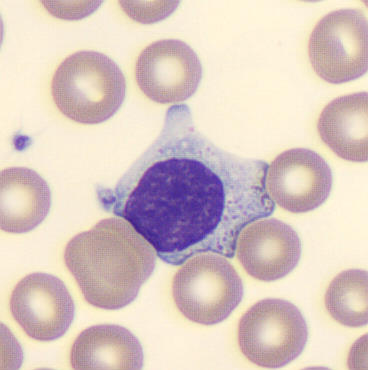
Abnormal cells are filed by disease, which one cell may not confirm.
Microscope photo of a blood film.
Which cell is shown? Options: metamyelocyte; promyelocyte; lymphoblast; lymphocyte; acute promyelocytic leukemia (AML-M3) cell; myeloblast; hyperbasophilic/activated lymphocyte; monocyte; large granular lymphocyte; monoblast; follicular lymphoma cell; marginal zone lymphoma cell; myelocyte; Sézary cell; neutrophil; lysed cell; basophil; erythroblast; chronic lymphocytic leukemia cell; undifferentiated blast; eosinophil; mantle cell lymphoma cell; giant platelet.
This is a large granular lymphocyte.